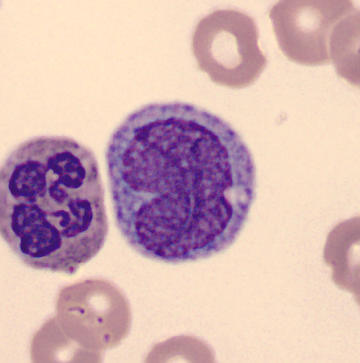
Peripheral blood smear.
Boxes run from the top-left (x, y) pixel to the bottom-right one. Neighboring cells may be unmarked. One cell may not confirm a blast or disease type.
Neutrophil: (0, 133) to (111, 275)
Monocyte: (102, 99) to (259, 266)